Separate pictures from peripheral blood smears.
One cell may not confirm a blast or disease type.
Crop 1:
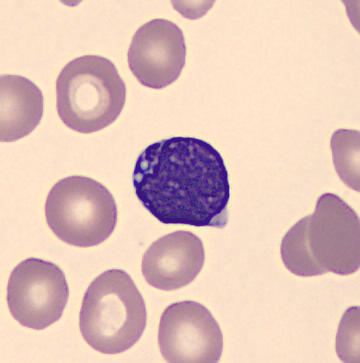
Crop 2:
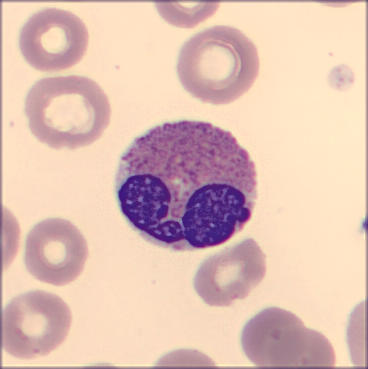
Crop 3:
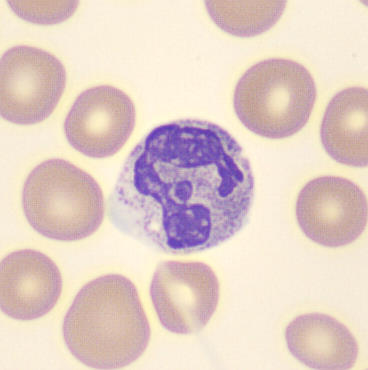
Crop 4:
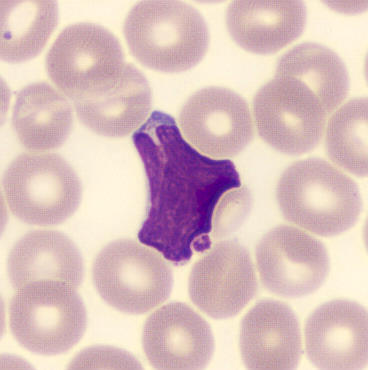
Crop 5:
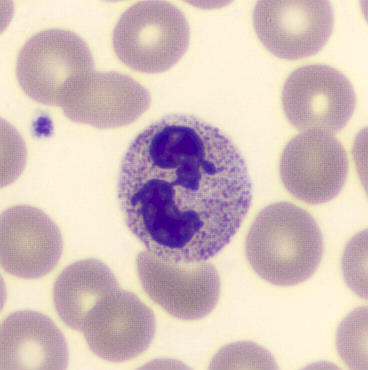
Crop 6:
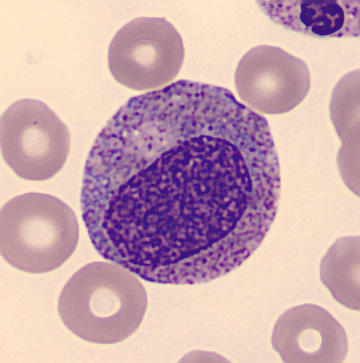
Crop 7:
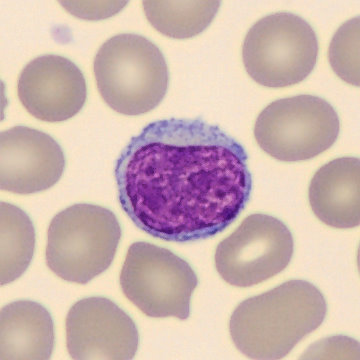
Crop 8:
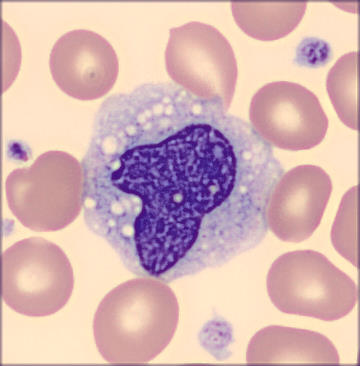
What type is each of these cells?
Crop 1: lymphoblast
Crop 2: eosinophil
Crop 3: neutrophil
Crop 4: follicular lymphoma cell
Crop 5: neutrophil
Crop 6: promyelocyte
Crop 7: chronic lymphocytic leukemia cell
Crop 8: monocyte